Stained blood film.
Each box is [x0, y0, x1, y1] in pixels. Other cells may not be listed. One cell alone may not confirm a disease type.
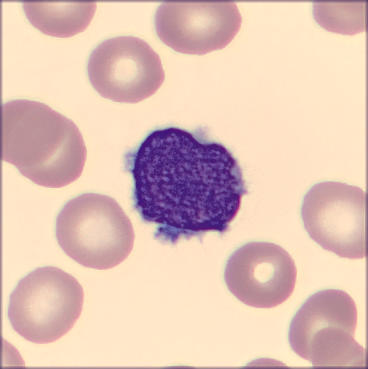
Lymphoblast: [124, 123, 246, 243]